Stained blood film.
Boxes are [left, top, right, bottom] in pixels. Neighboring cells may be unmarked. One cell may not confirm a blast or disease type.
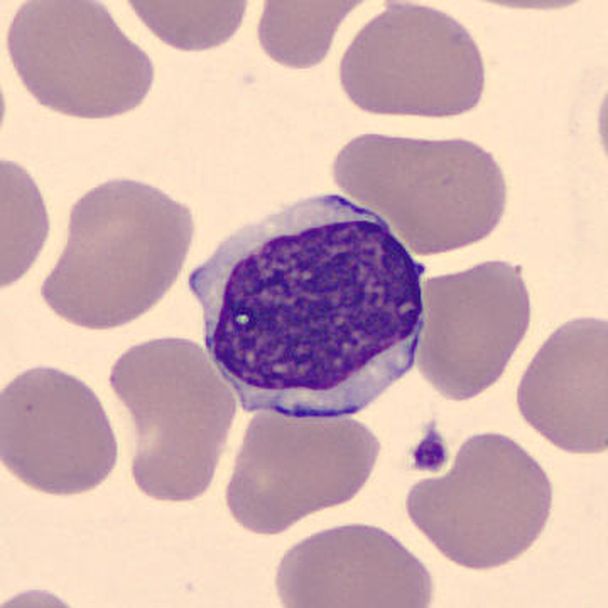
[193, 191, 427, 422]: marginal zone lymphoma cell